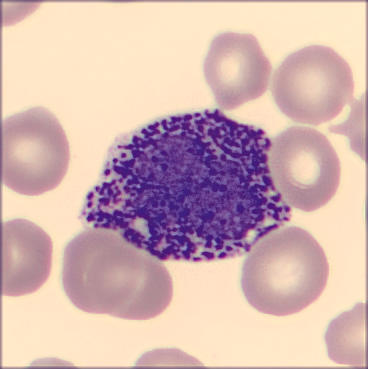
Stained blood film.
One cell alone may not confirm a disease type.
The cell is a basophil.